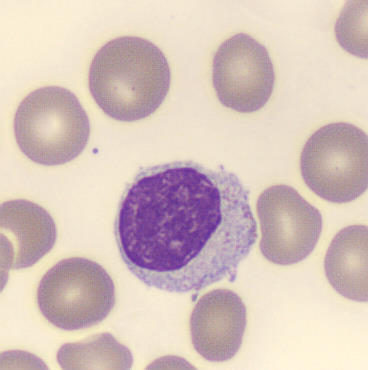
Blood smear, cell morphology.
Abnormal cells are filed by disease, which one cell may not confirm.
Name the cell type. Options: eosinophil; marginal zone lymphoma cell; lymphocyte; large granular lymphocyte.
Large granular lymphocyte.